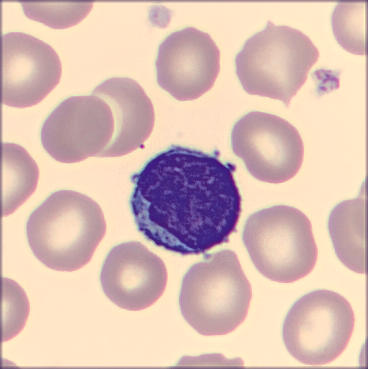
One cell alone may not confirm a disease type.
Stained blood film.
Lymphocyte.